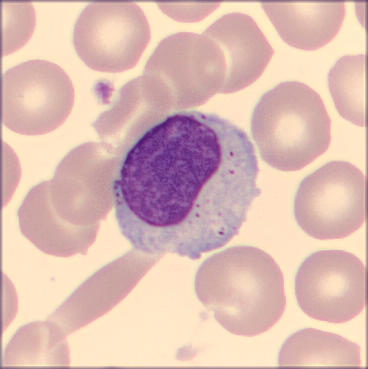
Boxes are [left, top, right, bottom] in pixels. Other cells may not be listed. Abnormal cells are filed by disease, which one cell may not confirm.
Peripheral blood smear.
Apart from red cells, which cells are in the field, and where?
Large granular lymphocyte: [112, 110, 259, 262]